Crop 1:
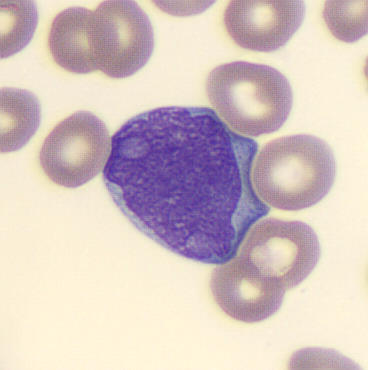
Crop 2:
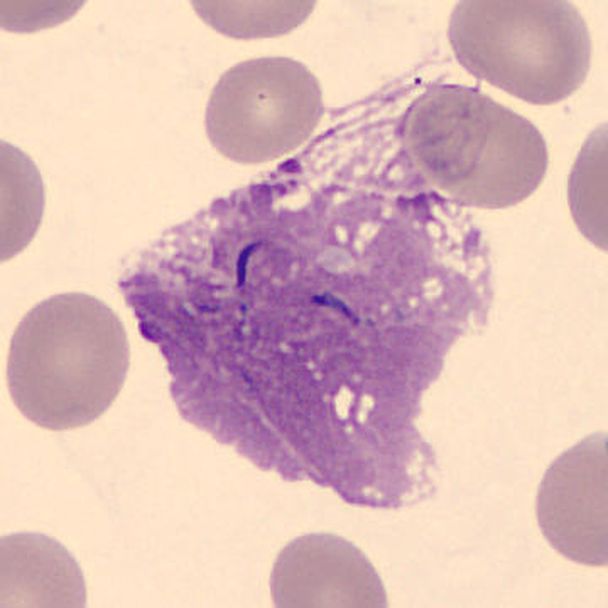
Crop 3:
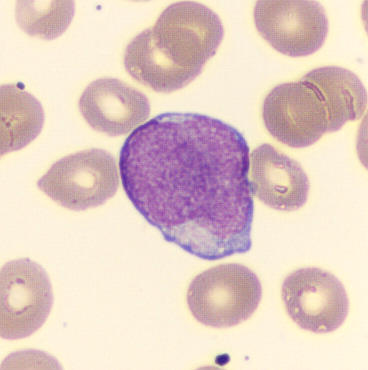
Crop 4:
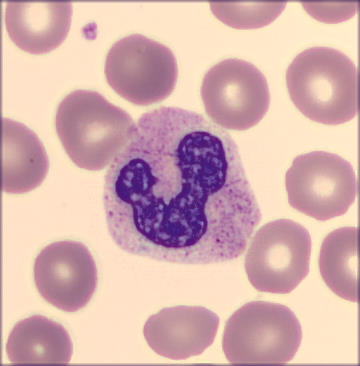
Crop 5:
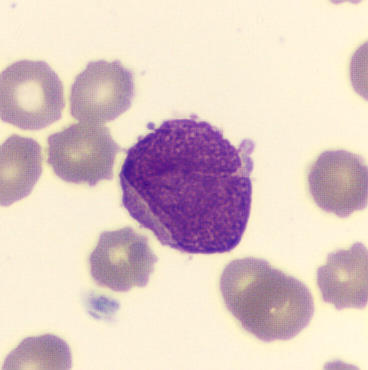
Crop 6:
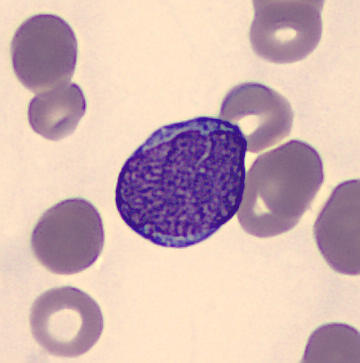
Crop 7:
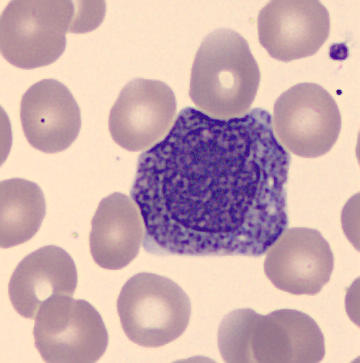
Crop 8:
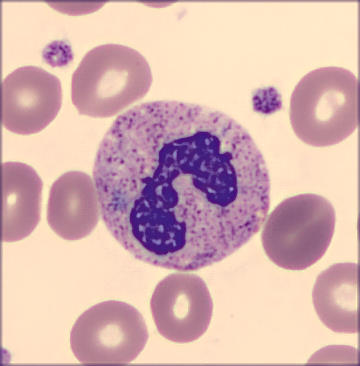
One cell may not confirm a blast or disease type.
Separate pictures from peripheral blood smears.
Crop 1: myeloblast
Crop 2: lysed cell
Crop 3: acute promyelocytic leukemia (AML-M3) cell
Crop 4: neutrophil
Crop 5: acute promyelocytic leukemia (AML-M3) cell
Crop 6: lymphoblast
Crop 7: promyelocyte
Crop 8: neutrophil